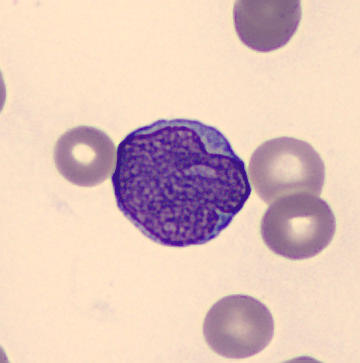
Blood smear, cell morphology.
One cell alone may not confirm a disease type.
Cell type: lymphoblast.